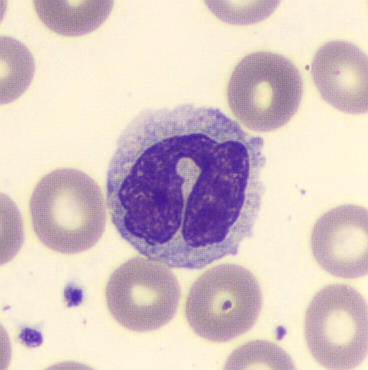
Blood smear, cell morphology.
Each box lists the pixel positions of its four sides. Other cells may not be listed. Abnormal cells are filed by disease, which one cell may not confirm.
Monocyte: left=102, top=102, right=267, bottom=271